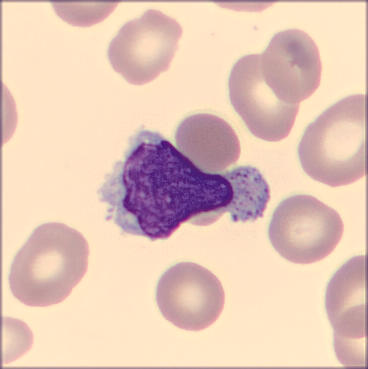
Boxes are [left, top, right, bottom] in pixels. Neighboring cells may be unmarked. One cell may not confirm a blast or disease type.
Stained blood film.
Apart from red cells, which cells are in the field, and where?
Large granular lymphocyte: [98, 126, 235, 242]